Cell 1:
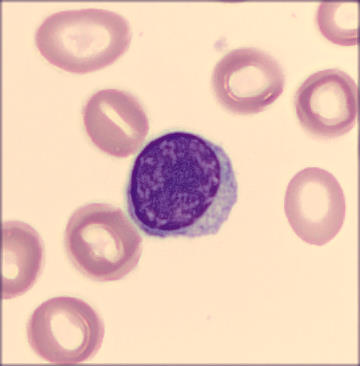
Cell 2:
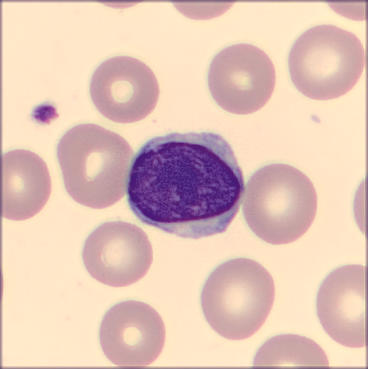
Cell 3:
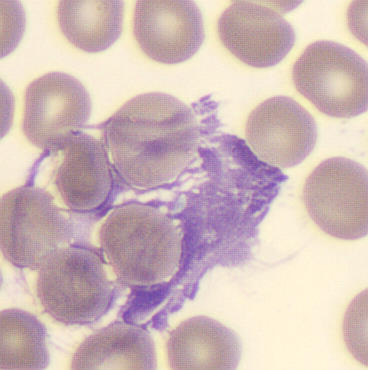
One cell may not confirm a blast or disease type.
Stained blood films; one typed cell per picture, not always from one patient.
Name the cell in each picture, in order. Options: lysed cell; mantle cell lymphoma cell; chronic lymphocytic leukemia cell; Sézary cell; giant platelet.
Cell 1: chronic lymphocytic leukemia cell
Cell 2: chronic lymphocytic leukemia cell
Cell 3: lysed cell